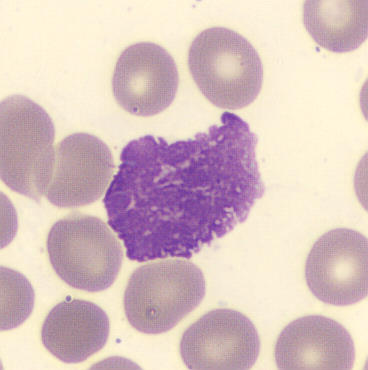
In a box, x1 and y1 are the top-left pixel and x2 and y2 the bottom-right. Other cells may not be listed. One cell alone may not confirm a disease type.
Microscope photo of a blood film.
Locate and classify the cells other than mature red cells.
Lysed cell: x1=102 y1=114 x2=265 y2=265